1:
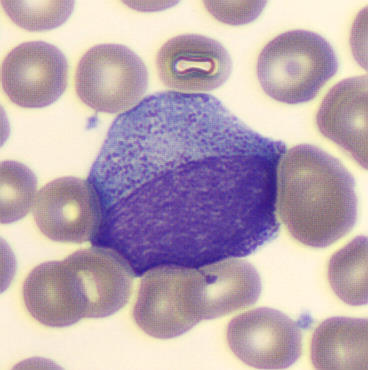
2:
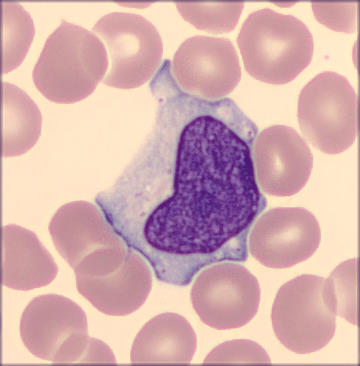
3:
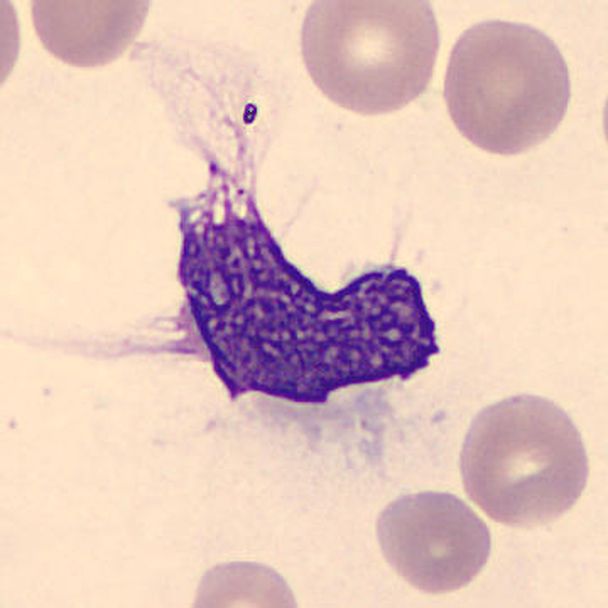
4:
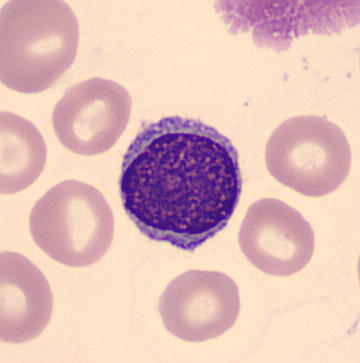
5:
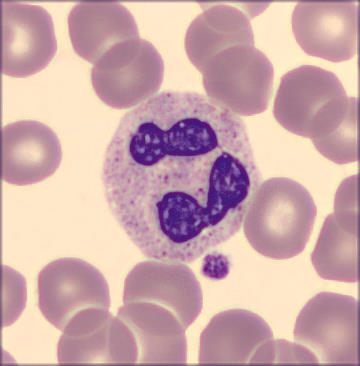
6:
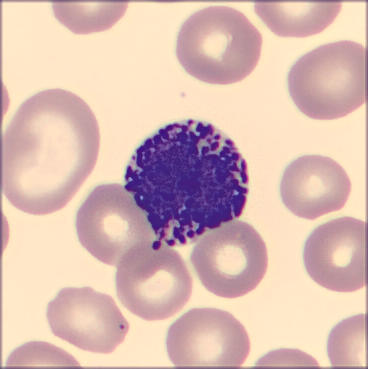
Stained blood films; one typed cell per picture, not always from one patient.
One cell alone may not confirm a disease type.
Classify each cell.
1: promyelocyte
2: hyperbasophilic/activated lymphocyte
3: lysed cell
4: marginal zone lymphoma cell
5: neutrophil
6: basophil